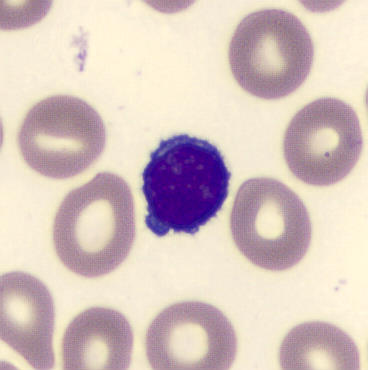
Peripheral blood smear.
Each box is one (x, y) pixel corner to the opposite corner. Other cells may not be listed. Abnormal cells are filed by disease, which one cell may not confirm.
(140, 130) to (232, 237): lymphocyte